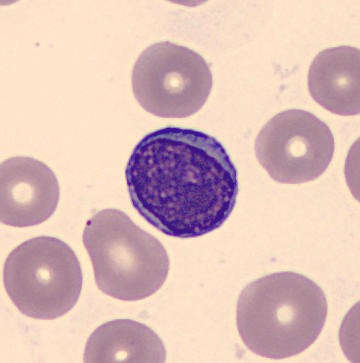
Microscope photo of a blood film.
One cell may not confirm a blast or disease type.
Chronic lymphocytic leukemia cell.